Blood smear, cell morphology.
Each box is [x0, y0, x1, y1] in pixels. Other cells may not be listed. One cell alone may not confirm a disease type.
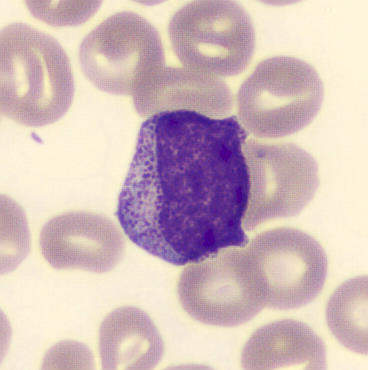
Promyelocyte: [113, 104, 260, 267]